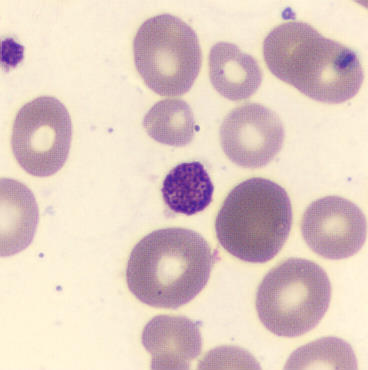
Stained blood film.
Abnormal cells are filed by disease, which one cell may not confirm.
Classified as a giant platelet.